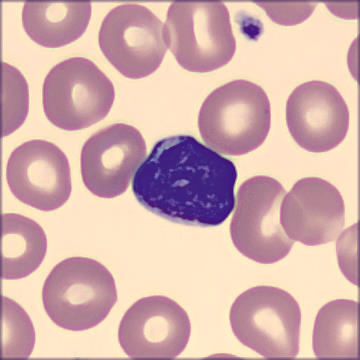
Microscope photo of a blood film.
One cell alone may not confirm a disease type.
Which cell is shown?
Chronic lymphocytic leukemia cell.